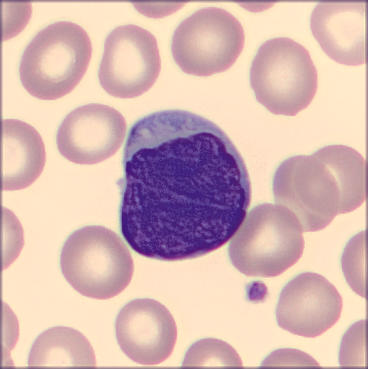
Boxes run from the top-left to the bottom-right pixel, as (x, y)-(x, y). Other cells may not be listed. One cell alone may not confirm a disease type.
Blood smear, cell morphology.
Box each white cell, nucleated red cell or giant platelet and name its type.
Sézary cell: (117, 105)-(250, 263)